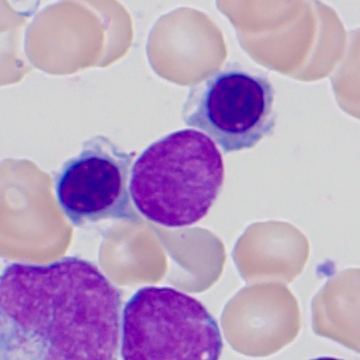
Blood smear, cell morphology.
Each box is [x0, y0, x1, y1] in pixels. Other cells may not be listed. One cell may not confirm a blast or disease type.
5 cells are marked: follicular lymphoma cell (3) and erythroblast (2).
Follicular lymphoma cell: [0, 246, 88, 360]
Erythroblast: [33, 128, 130, 227]
Follicular lymphoma cell: [124, 265, 240, 360]
Follicular lymphoma cell: [128, 126, 227, 228]
Erythroblast: [182, 53, 291, 143]